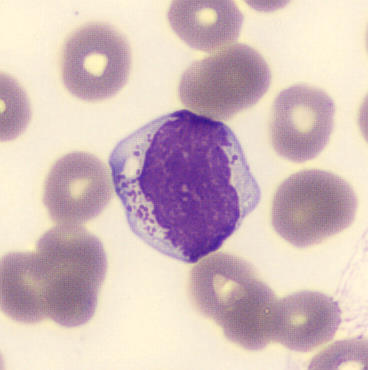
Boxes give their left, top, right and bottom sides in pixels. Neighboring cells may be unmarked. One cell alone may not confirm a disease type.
Stained blood film.
Large granular lymphocyte: left=108, top=107, right=261, bottom=264